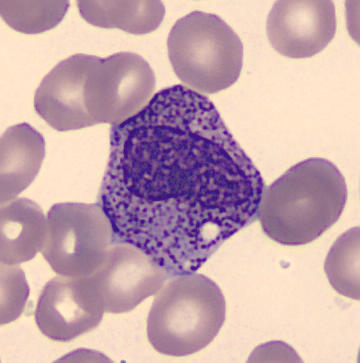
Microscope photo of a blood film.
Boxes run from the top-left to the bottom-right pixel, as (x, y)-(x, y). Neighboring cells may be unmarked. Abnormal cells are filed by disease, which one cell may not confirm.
(97, 84)-(266, 274): myelocyte